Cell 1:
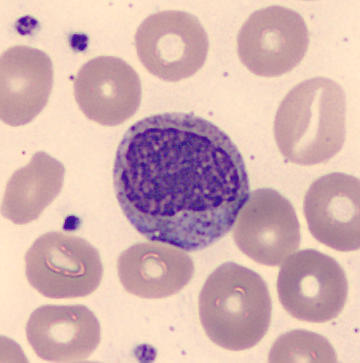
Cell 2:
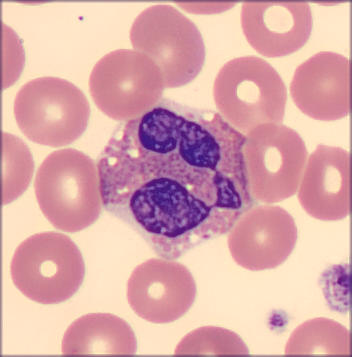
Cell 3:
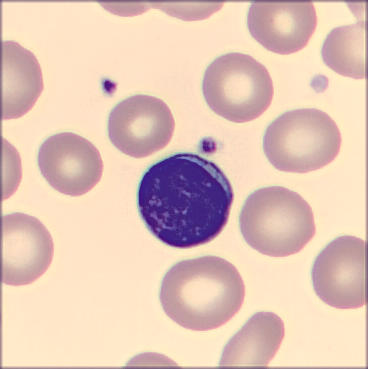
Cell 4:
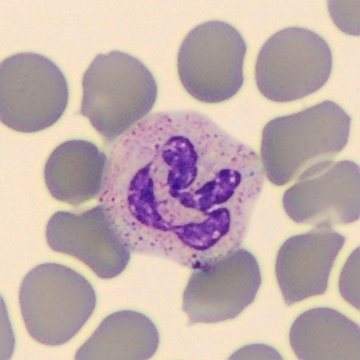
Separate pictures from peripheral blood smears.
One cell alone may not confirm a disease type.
Cell 1: myelocyte
Cell 2: eosinophil
Cell 3: chronic lymphocytic leukemia cell
Cell 4: neutrophil